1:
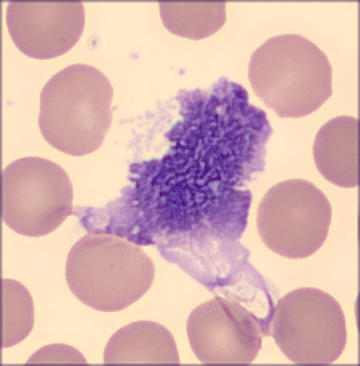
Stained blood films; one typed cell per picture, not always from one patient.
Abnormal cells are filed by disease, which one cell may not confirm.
Lysed cell.
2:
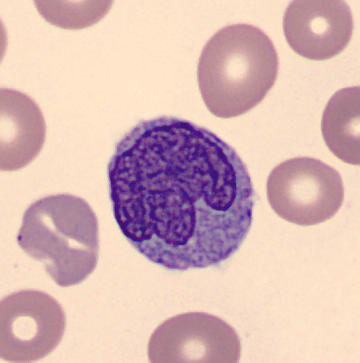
Monoblast.